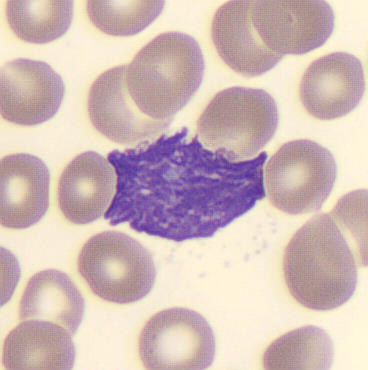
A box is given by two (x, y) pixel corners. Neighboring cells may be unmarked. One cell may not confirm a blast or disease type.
Peripheral blood smear.
Lysed cell: (102, 124)-(271, 244)